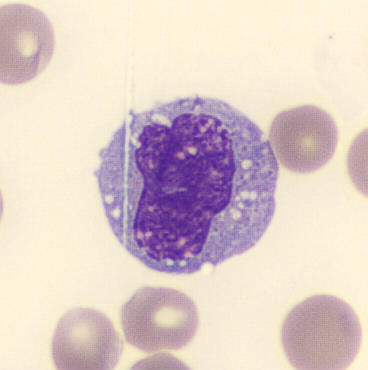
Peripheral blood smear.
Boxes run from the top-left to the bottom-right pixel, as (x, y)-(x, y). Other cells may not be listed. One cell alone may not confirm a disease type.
Monocyte: (107, 90)-(279, 277)